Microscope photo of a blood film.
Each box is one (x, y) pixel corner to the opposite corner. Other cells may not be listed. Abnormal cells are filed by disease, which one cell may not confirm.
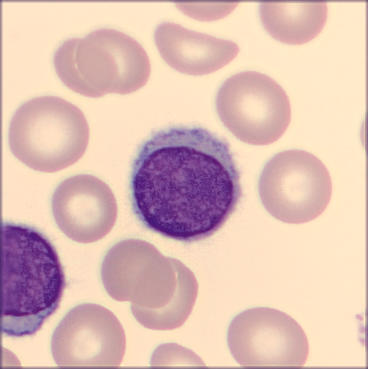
(0, 213) to (81, 329): lysed cell
(127, 123) to (242, 242): marginal zone lymphoma cell